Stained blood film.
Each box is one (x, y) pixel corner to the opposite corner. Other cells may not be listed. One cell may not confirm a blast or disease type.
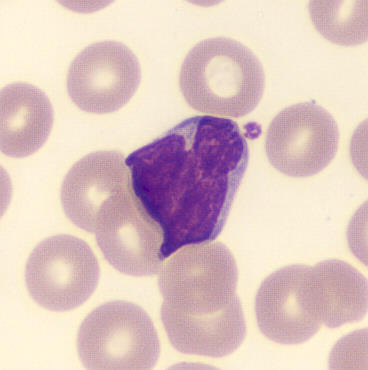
Follicular lymphoma cell: (126, 114) to (251, 257)